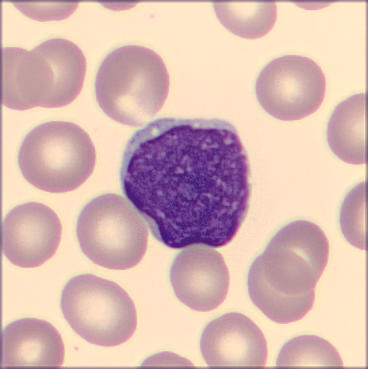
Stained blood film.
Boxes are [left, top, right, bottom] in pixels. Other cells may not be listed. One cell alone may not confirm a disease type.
[118, 114, 253, 250]: lymphoblast